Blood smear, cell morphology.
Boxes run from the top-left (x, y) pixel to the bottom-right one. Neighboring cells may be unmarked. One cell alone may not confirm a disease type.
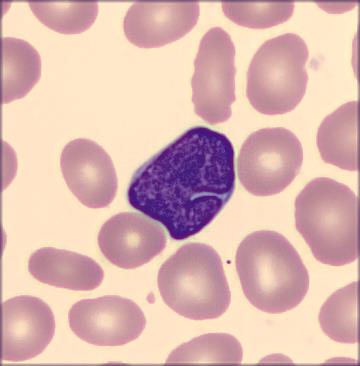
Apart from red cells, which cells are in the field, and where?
Lymphoblast: (126, 123) to (236, 240)